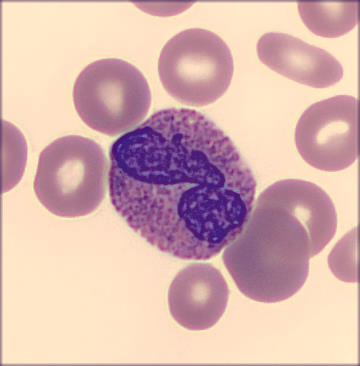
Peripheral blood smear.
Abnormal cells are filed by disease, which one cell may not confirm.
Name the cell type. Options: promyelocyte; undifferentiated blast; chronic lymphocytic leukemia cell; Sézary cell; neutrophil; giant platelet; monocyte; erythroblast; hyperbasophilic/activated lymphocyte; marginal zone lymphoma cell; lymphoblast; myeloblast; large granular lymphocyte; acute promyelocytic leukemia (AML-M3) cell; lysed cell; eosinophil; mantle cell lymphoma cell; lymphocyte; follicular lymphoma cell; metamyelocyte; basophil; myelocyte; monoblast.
Eosinophil.